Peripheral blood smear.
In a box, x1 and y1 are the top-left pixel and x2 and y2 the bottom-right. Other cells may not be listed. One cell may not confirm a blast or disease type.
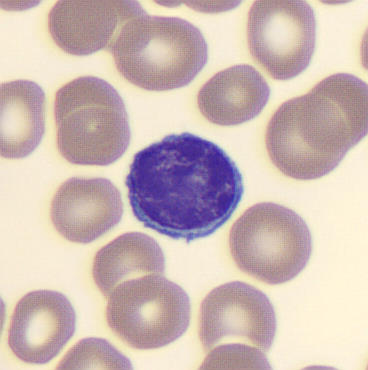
x1=124 y1=129 x2=246 y2=243: chronic lymphocytic leukemia cell